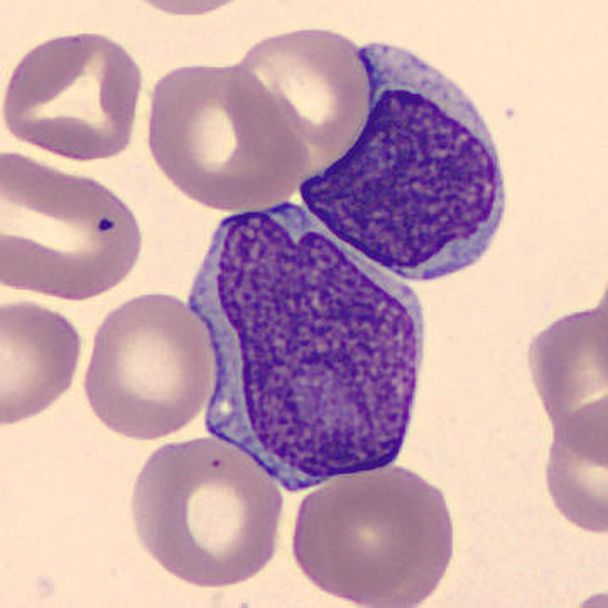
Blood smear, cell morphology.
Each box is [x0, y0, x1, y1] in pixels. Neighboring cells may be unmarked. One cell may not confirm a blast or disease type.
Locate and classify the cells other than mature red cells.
Myeloblast: [186, 200, 426, 492]
Myeloblast: [301, 41, 509, 290]